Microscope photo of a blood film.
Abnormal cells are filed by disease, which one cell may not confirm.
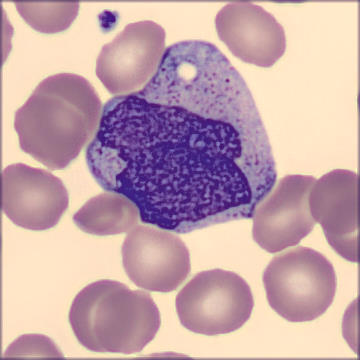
Classified as an acute promyelocytic leukemia (AML-M3) cell.